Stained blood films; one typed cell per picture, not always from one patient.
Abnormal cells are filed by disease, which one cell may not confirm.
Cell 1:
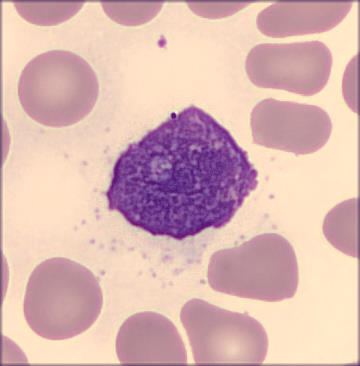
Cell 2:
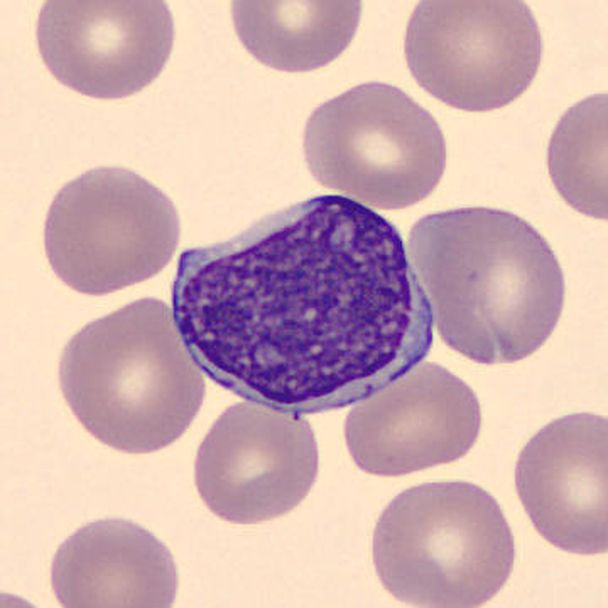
Cell 1: lysed cell
Cell 2: lymphocyte